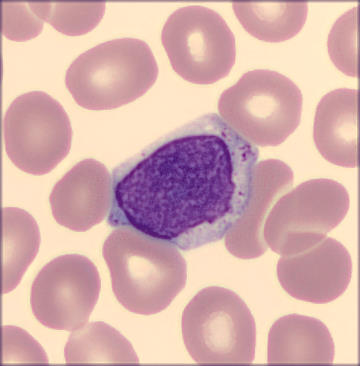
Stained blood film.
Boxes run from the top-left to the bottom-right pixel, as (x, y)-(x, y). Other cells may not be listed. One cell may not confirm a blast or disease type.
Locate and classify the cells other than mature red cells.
Large granular lymphocyte: (108, 112)-(255, 253)